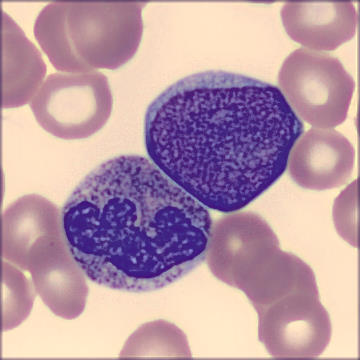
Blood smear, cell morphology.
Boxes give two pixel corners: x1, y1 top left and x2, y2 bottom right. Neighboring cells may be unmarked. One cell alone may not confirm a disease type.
Undifferentiated blast: x1=51 y1=173 x2=191 y2=289
Undifferentiated blast: x1=142 y1=66 x2=301 y2=211